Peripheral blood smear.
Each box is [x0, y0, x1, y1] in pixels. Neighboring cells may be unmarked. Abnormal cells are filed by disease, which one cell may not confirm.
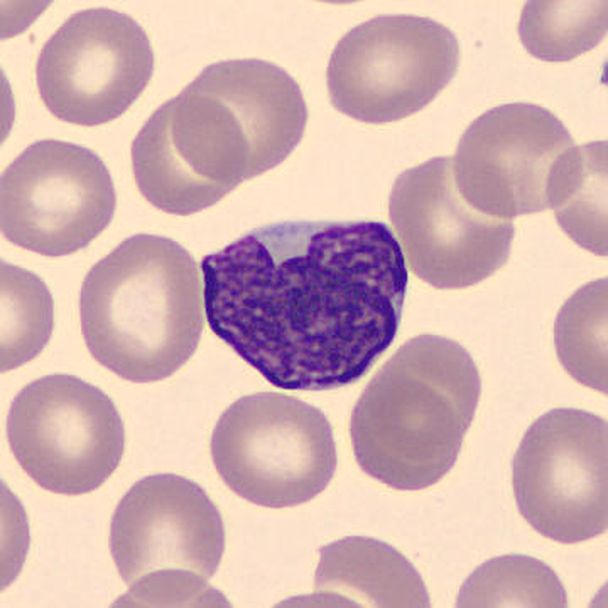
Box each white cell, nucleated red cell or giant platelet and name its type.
Follicular lymphoma cell: [200, 217, 410, 394]